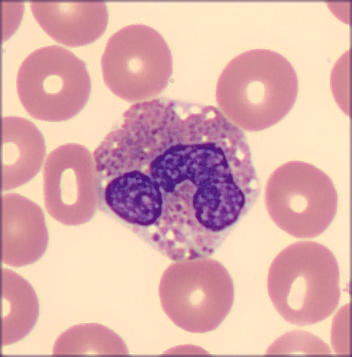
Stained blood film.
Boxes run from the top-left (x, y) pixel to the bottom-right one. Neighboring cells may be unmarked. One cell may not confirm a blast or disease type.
(90, 96) to (256, 264): eosinophil